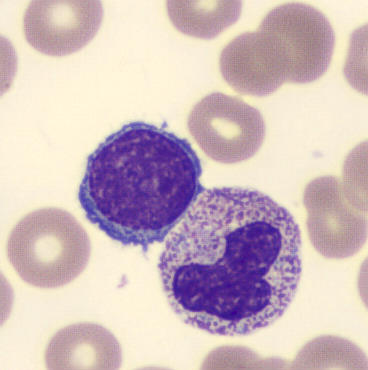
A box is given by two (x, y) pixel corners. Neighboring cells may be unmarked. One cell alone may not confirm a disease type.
Peripheral blood smear.
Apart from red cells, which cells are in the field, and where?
Marginal zone lymphoma cell: (76, 118)-(205, 249)
Neutrophil: (156, 182)-(304, 337)